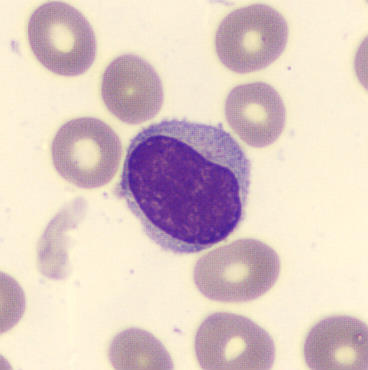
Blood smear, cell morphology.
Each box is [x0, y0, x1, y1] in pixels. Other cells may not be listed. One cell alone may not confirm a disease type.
Lymphocyte: [119, 116, 254, 257]